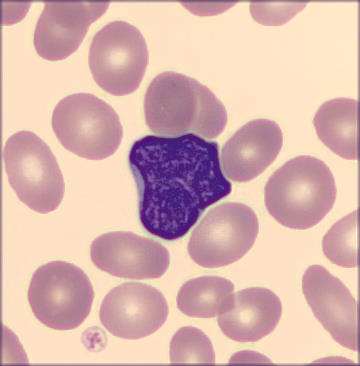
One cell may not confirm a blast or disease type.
Blood smear, cell morphology.
The cell is a lymphoblast.